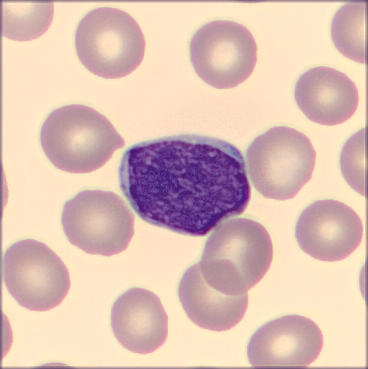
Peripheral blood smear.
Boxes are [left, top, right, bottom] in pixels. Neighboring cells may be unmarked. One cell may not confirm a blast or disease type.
Chronic lymphocytic leukemia cell: [119, 132, 251, 237]